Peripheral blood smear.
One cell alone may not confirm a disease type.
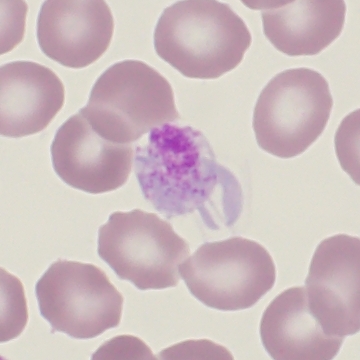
The cell is a giant platelet.